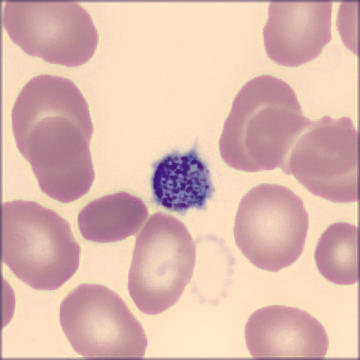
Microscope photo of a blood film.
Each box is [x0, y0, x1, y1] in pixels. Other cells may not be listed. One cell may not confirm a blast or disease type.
Giant platelet: [150, 150, 214, 213]